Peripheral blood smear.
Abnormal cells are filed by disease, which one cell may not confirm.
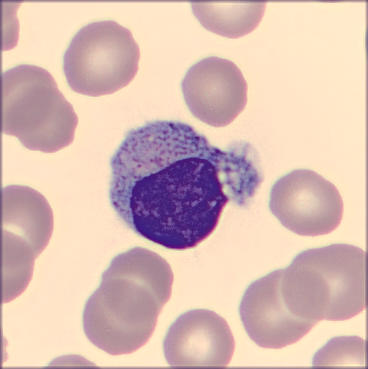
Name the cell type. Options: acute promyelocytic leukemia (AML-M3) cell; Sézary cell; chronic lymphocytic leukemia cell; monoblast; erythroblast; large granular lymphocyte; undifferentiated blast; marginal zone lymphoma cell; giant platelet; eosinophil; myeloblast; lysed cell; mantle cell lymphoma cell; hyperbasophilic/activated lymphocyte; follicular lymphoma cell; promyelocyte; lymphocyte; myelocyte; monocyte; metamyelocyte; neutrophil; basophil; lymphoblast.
The cell is a large granular lymphocyte.